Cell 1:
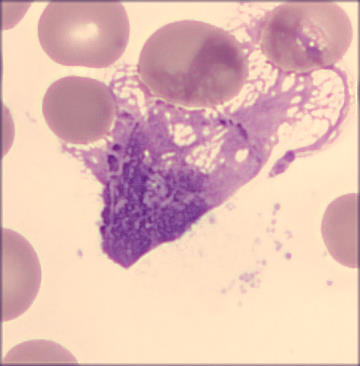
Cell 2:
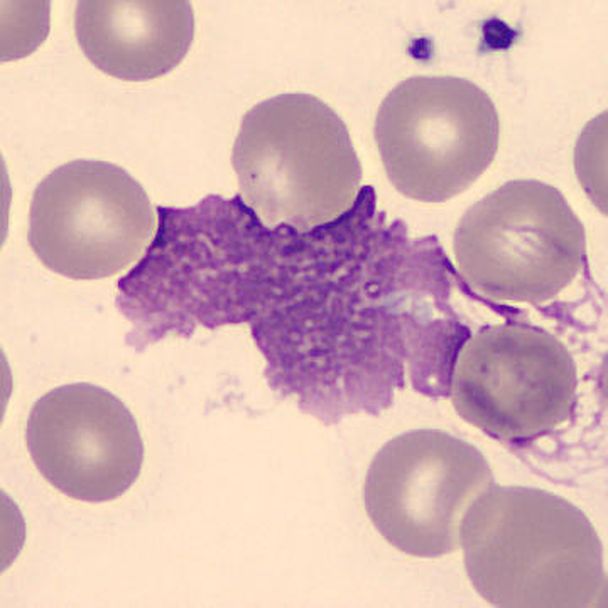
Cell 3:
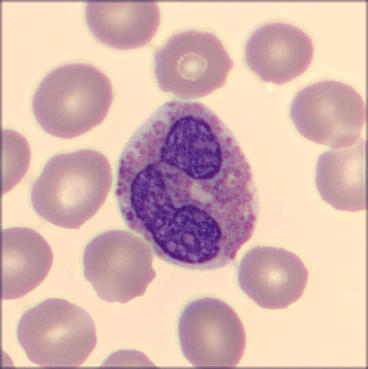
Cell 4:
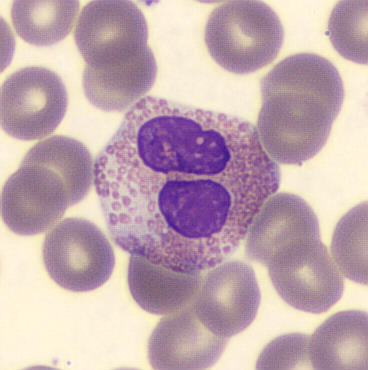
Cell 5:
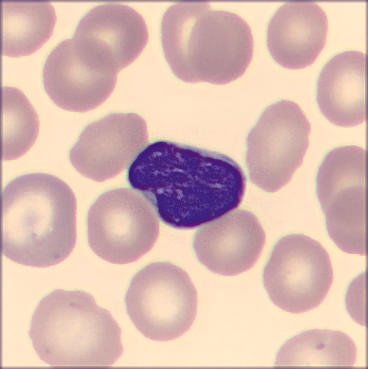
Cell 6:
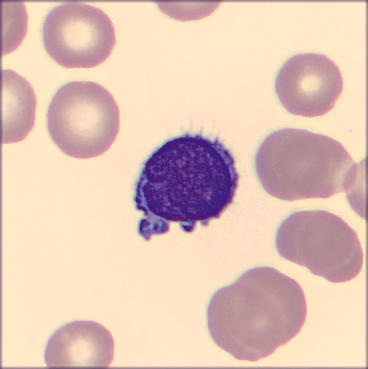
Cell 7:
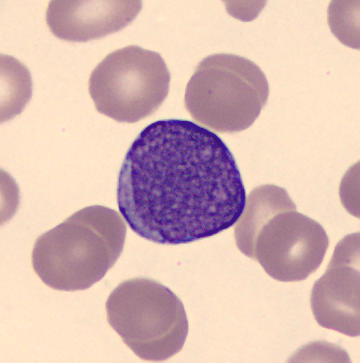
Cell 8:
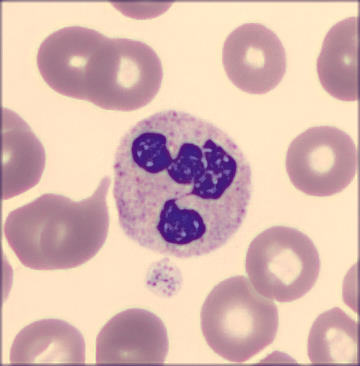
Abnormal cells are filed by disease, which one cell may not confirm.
Stained blood films; one typed cell per picture, not always from one patient.
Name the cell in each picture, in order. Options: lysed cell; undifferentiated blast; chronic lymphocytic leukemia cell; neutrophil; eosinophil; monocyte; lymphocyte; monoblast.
Cell 1: lysed cell
Cell 2: lysed cell
Cell 3: eosinophil
Cell 4: eosinophil
Cell 5: chronic lymphocytic leukemia cell
Cell 6: chronic lymphocytic leukemia cell
Cell 7: undifferentiated blast
Cell 8: neutrophil